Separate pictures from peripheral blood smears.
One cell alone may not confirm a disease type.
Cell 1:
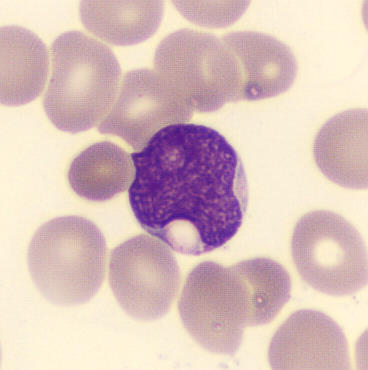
Monoblast.
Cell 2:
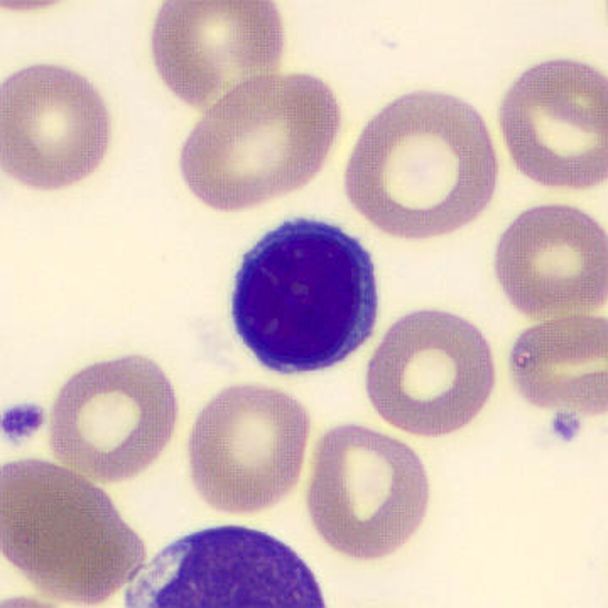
Lymphocyte.